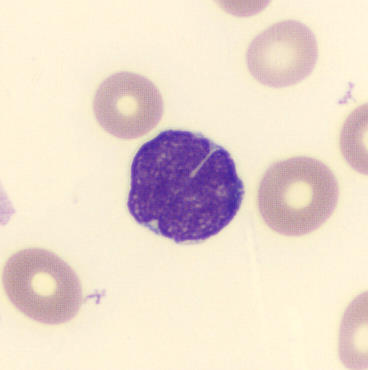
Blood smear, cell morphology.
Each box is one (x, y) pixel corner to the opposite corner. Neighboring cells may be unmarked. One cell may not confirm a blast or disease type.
Mantle cell lymphoma cell: (125, 125) to (245, 245)